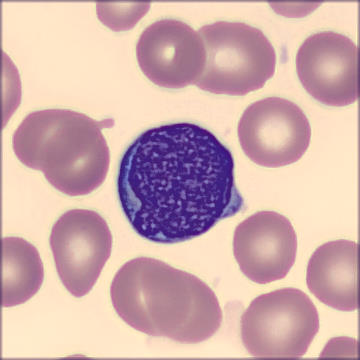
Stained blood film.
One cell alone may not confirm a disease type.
The cell is a lymphoblast.